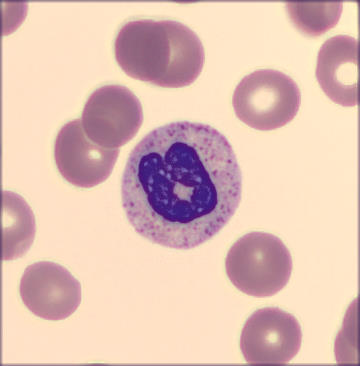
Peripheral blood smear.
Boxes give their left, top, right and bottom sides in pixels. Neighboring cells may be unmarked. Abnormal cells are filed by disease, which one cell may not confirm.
Neutrophil: left=119, top=119, right=243, bottom=250